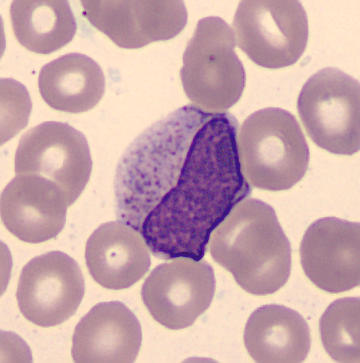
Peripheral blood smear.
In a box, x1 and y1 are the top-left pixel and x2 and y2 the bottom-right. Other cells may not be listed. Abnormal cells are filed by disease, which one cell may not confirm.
x1=111 y1=104 x2=251 y2=262: metamyelocyte